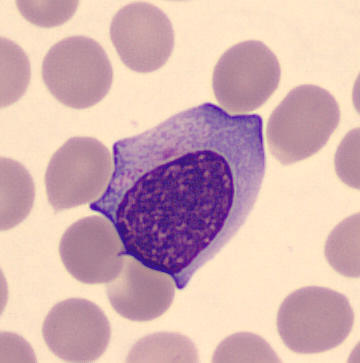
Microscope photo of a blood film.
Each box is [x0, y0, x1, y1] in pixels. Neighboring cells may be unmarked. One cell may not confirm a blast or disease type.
[93, 100, 265, 289]: hyperbasophilic/activated lymphocyte